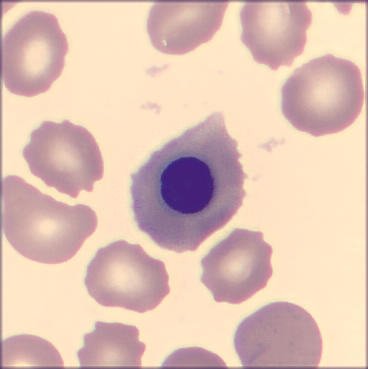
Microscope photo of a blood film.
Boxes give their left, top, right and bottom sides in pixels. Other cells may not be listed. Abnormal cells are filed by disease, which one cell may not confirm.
left=129, top=115, right=244, bottom=252: erythroblast